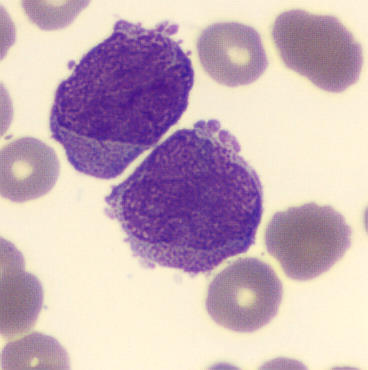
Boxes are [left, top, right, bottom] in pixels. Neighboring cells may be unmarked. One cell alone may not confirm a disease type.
Stained blood film.
Acute promyelocytic leukemia (AML-M3) cell: [47, 16, 196, 182]
Acute promyelocytic leukemia (AML-M3) cell: [103, 119, 266, 275]